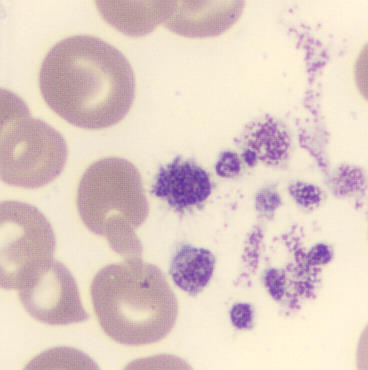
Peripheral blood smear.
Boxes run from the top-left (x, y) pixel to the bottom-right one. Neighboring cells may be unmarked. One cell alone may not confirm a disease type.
Giant platelet: (150, 155) to (216, 218)
Giant platelet: (168, 244) to (216, 295)